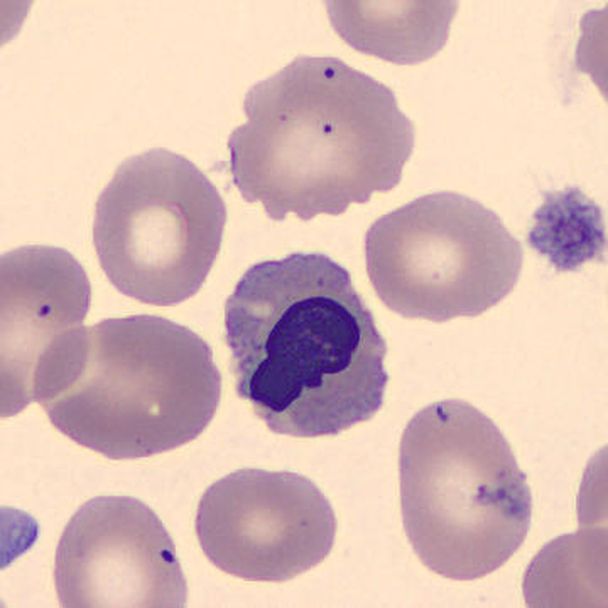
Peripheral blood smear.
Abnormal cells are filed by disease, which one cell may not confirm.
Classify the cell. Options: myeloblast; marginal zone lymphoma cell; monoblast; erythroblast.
The cell is an erythroblast.